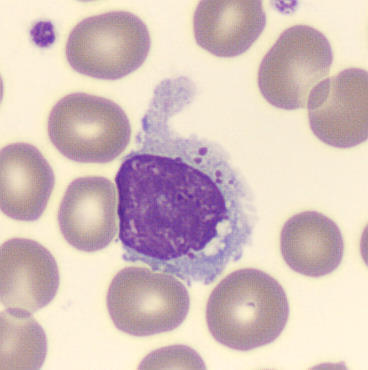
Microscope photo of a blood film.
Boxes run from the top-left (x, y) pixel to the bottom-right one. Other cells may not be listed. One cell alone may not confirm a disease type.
(109, 134) to (254, 287): large granular lymphocyte